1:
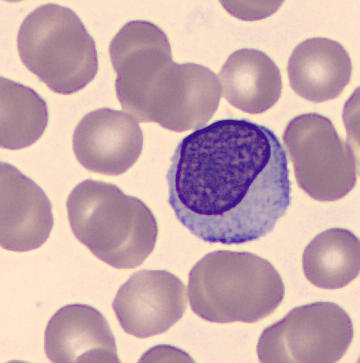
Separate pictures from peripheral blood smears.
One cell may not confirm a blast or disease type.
Hyperbasophilic/activated lymphocyte.
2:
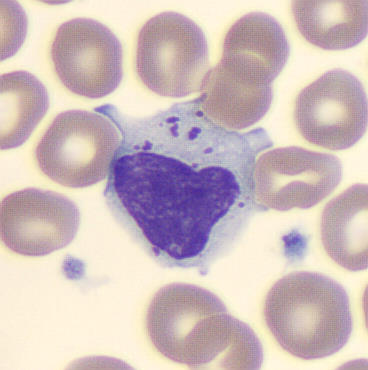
Large granular lymphocyte.
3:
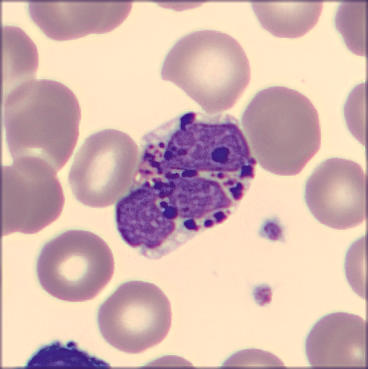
Basophil.
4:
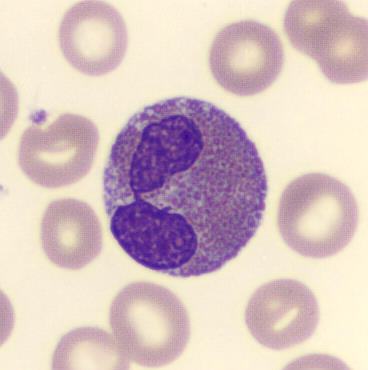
Eosinophil.